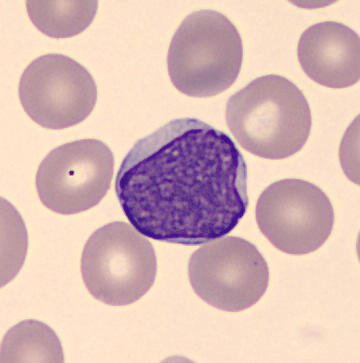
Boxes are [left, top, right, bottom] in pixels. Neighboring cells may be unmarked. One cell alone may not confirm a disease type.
Blood smear, cell morphology.
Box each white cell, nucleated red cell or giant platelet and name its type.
Mantle cell lymphoma cell: [114, 116, 250, 247]